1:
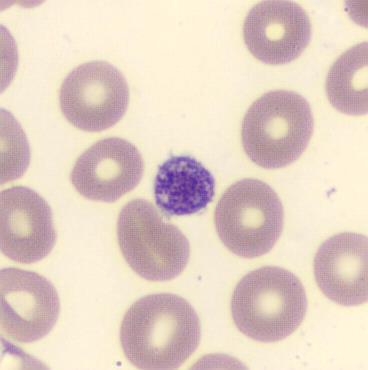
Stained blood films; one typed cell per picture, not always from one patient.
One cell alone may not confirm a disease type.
Giant platelet.
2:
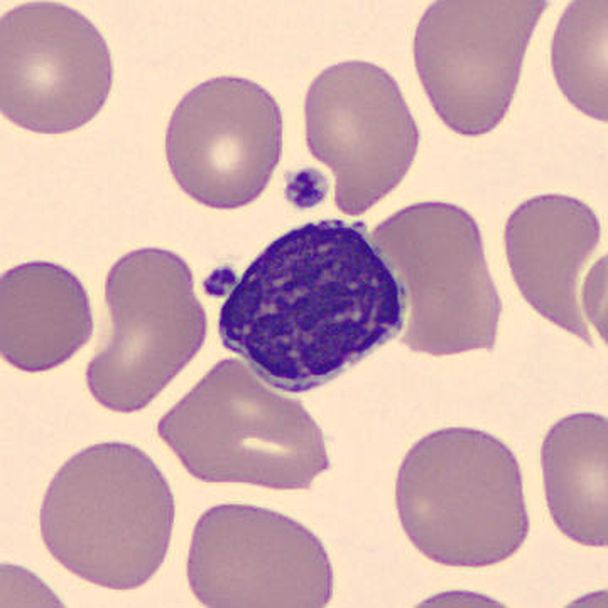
Chronic lymphocytic leukemia cell.
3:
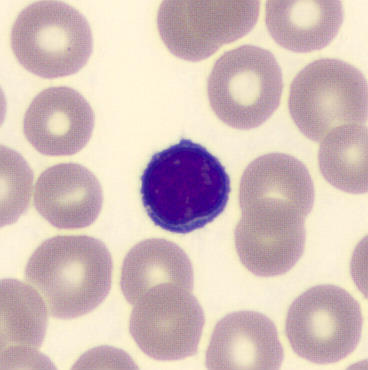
Lymphocyte.
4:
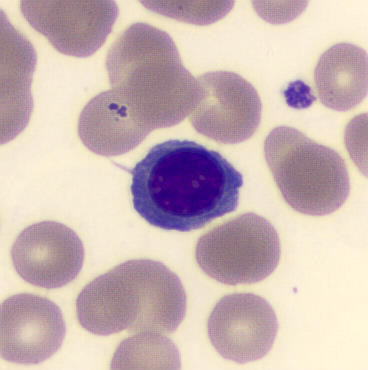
Erythroblast.